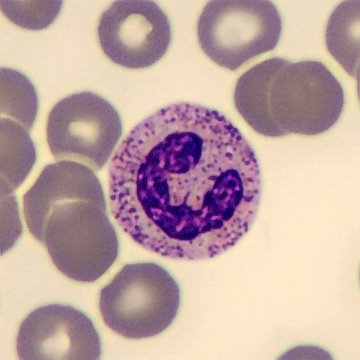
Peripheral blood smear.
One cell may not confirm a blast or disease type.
Classified as a neutrophil.